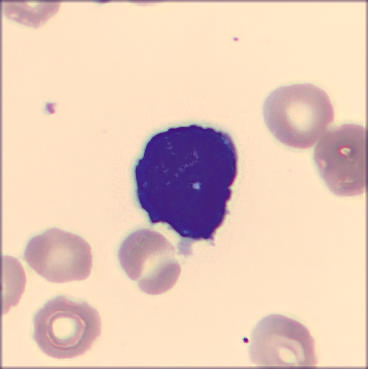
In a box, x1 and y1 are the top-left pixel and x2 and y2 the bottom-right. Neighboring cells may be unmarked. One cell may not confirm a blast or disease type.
Stained blood film.
Lymphoblast: x1=131 y1=119 x2=239 y2=241